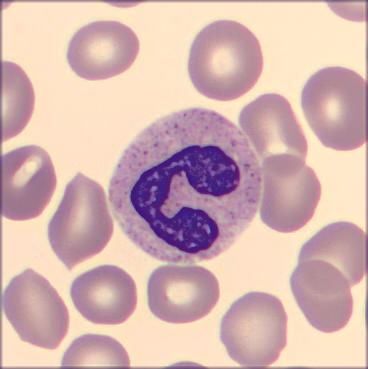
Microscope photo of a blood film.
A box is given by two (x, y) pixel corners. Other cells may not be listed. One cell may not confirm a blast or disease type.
Neutrophil: (107, 107)-(263, 264)